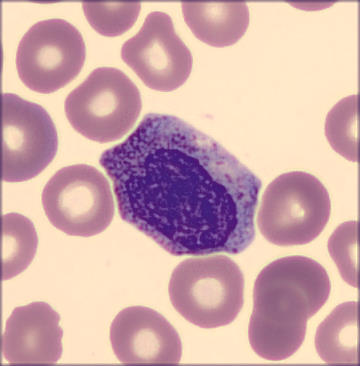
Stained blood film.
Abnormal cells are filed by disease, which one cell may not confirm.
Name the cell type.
Myelocyte.